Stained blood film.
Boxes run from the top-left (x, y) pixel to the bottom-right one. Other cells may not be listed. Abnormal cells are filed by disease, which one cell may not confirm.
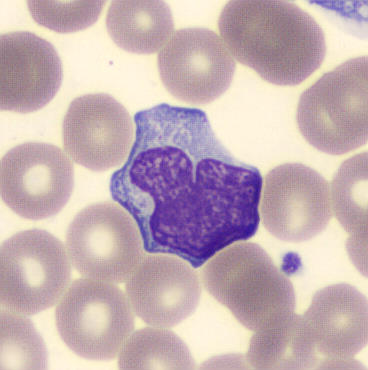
Hyperbasophilic/activated lymphocyte: (108, 103) to (263, 267)